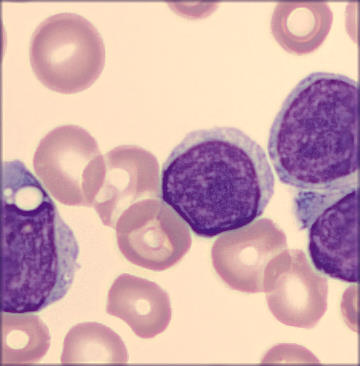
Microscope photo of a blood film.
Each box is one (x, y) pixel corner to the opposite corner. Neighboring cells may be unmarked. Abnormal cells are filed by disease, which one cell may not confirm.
3 cells are marked: chronic lymphocytic leukemia cell (3).
(159, 124) to (275, 239): chronic lymphocytic leukemia cell
(267, 64) to (360, 288): chronic lymphocytic leukemia cell
(304, 187) to (359, 281): chronic lymphocytic leukemia cell